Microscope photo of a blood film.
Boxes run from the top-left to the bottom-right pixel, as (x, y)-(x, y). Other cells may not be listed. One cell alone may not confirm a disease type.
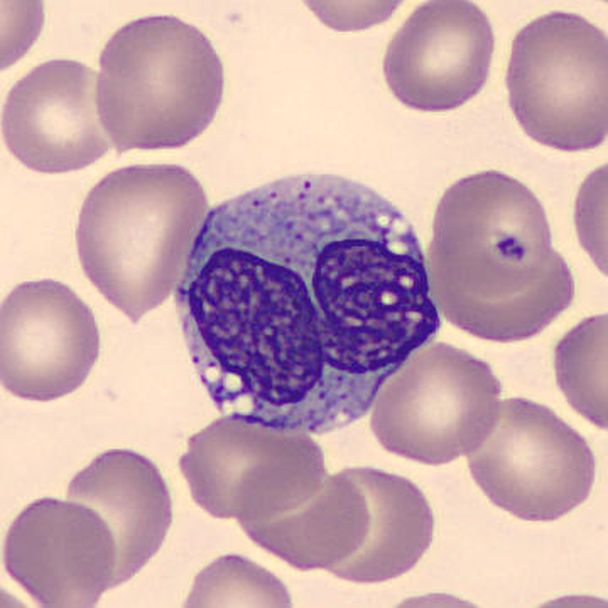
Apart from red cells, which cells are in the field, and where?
Monocyte: (174, 172)-(441, 436)